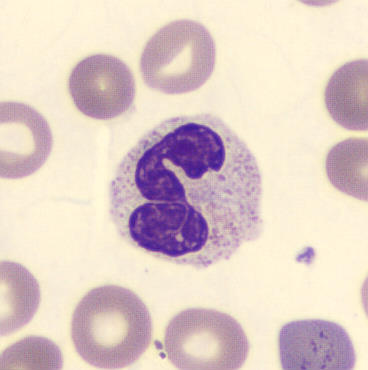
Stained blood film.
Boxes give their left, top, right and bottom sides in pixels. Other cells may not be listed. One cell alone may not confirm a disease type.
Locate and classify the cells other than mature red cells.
Neutrophil: left=106, top=113, right=265, bottom=269